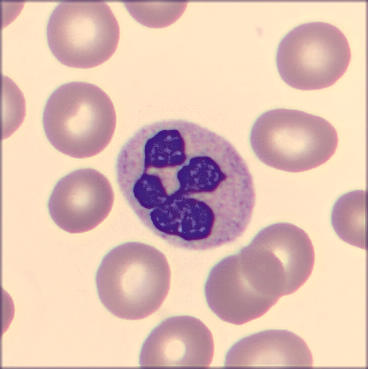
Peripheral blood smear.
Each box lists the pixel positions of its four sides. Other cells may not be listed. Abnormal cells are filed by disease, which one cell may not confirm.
left=115, top=118, right=256, bottom=252: neutrophil